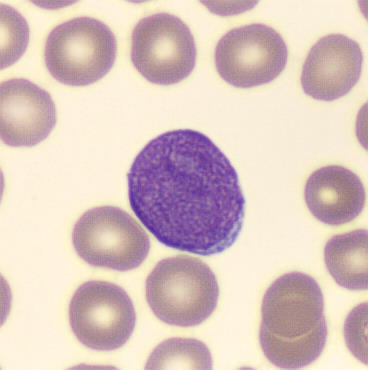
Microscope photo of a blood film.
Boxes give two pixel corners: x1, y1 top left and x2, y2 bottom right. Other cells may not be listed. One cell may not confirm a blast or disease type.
Undifferentiated blast: x1=125 y1=125 x2=247 y2=258